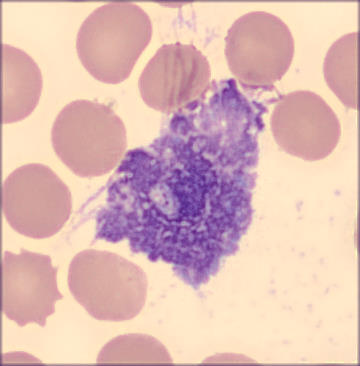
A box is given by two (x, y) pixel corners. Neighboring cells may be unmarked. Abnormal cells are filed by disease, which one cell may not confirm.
Stained blood film.
(88, 82)-(265, 292): lysed cell